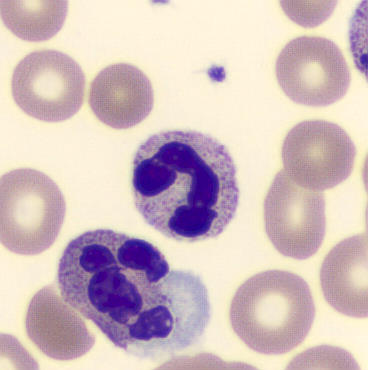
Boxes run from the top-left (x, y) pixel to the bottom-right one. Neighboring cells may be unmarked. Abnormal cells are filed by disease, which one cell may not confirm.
Blood smear, cell morphology.
Neutrophil: (55, 226) to (210, 360)
Neutrophil: (130, 126) to (241, 242)